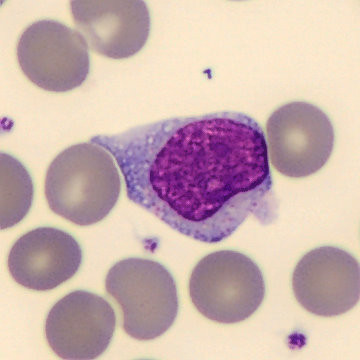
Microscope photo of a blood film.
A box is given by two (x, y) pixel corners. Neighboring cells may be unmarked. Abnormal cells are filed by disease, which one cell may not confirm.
Lymphocyte: (116, 108)-(279, 244)